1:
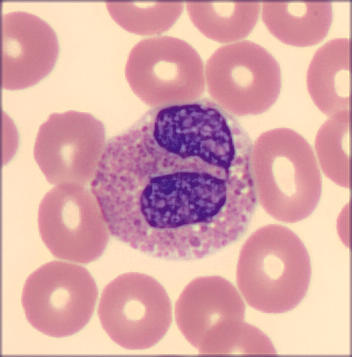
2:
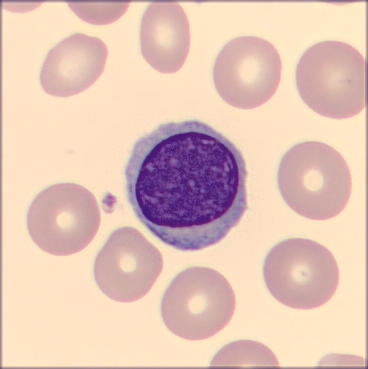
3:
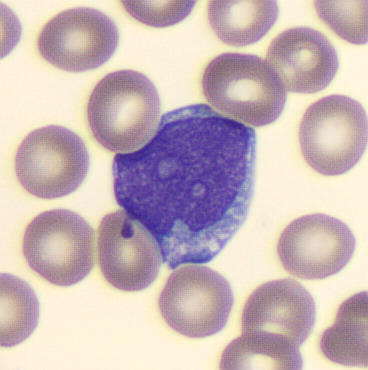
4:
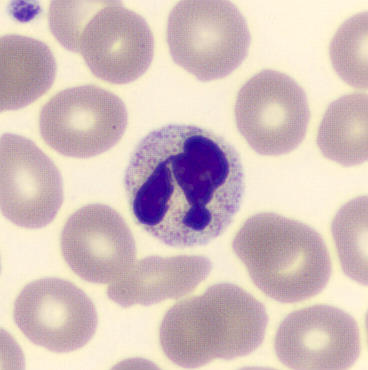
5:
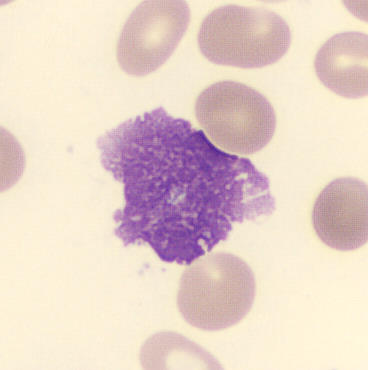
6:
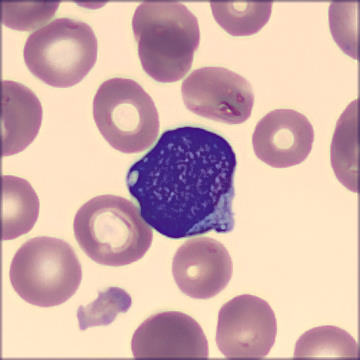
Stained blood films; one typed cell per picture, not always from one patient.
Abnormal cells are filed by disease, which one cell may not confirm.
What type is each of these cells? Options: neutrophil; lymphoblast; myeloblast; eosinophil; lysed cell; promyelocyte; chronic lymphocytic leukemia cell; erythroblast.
1: eosinophil
2: lymphoblast
3: myeloblast
4: neutrophil
5: lysed cell
6: lymphoblast